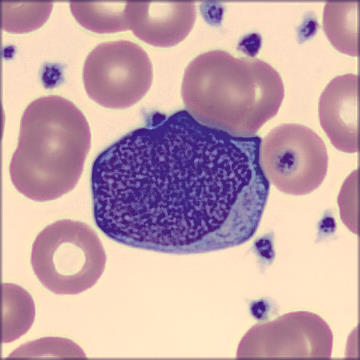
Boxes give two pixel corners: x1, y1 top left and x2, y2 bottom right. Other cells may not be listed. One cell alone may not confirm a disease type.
Blood smear, cell morphology.
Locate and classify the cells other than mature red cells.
Myeloblast: x1=88 y1=107 x2=267 y2=257